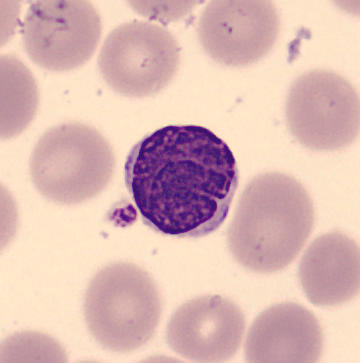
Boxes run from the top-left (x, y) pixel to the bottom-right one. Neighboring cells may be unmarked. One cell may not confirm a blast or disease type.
Microscope photo of a blood film.
(124, 122) to (238, 238): Sézary cell